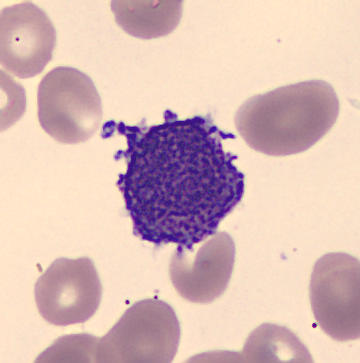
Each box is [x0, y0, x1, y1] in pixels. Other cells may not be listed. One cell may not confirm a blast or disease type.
Stained blood film.
[114, 106, 245, 249]: acute promyelocytic leukemia (AML-M3) cell